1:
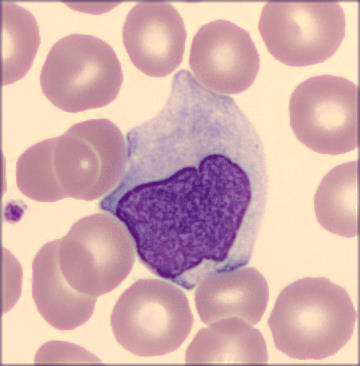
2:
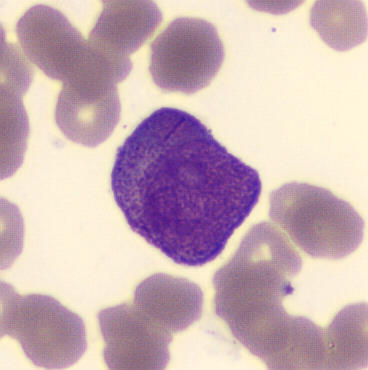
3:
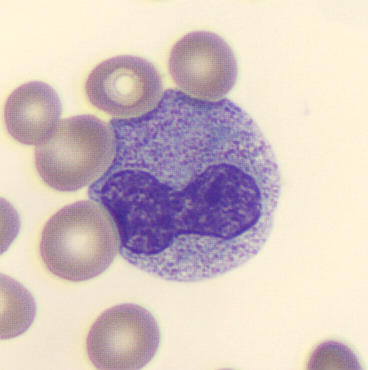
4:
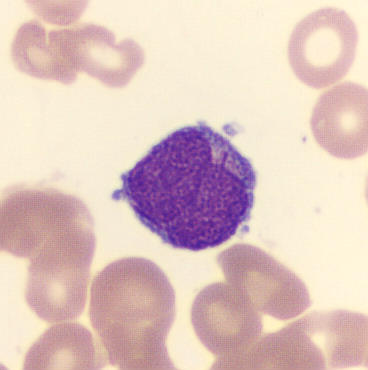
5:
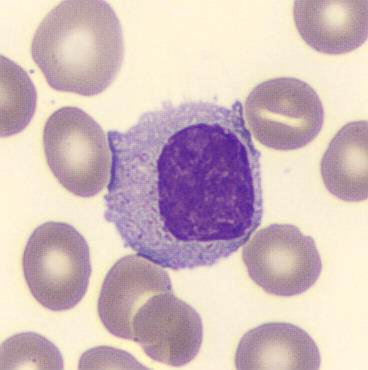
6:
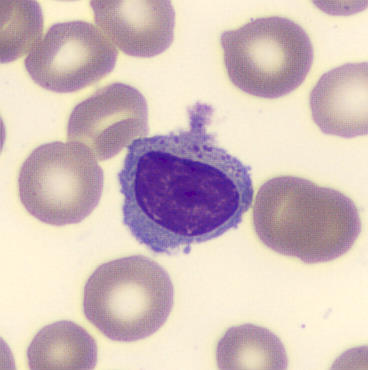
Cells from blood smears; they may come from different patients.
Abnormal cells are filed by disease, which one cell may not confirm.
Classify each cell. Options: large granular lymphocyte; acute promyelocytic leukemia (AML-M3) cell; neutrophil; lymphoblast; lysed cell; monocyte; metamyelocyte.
1: monocyte
2: acute promyelocytic leukemia (AML-M3) cell
3: metamyelocyte
4: acute promyelocytic leukemia (AML-M3) cell
5: large granular lymphocyte
6: large granular lymphocyte